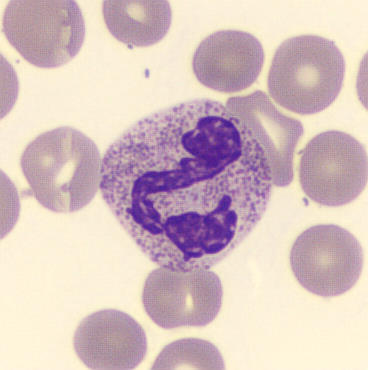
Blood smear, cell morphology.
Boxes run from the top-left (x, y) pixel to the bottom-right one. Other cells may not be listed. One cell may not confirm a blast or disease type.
Neutrophil: (97, 96) to (275, 276)